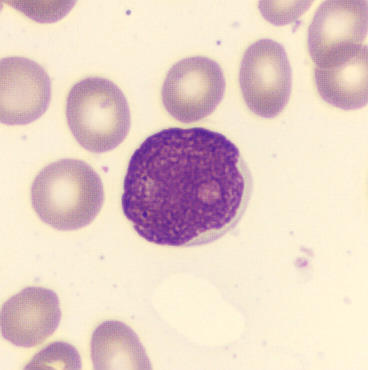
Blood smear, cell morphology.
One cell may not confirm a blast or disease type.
This is a lymphoblast.